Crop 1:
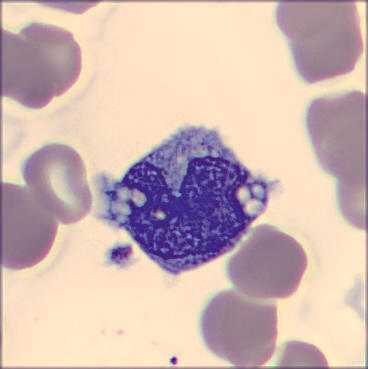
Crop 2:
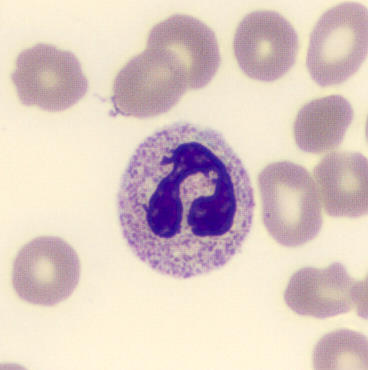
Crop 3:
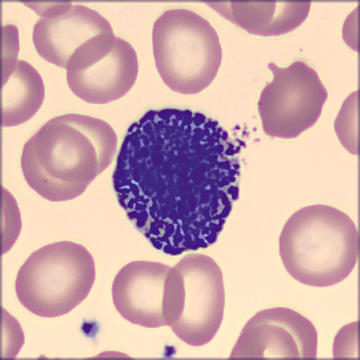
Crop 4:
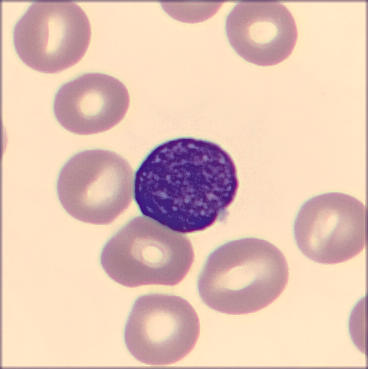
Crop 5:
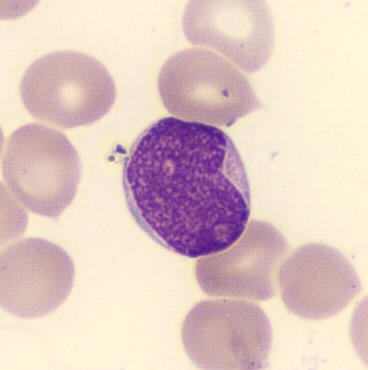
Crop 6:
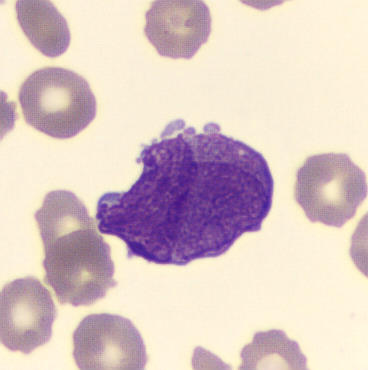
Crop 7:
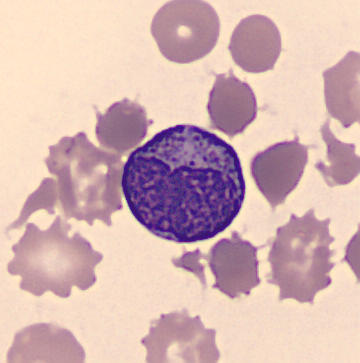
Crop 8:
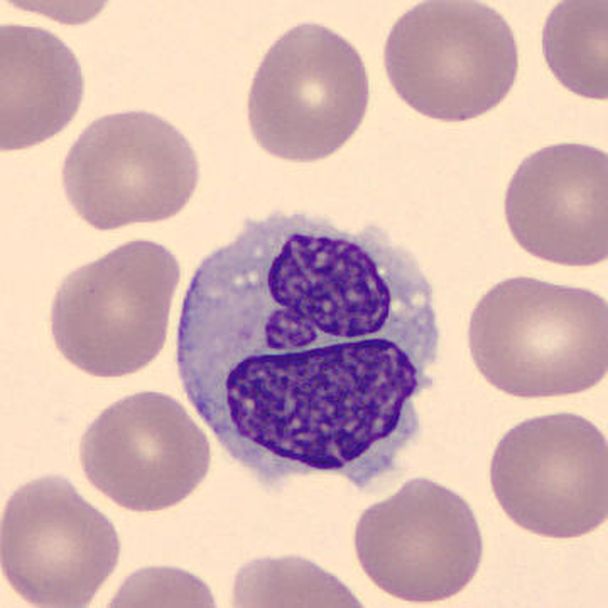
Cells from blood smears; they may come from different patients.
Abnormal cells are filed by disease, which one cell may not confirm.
Crop 1: monocyte
Crop 2: neutrophil
Crop 3: basophil
Crop 4: lymphoblast
Crop 5: undifferentiated blast
Crop 6: acute promyelocytic leukemia (AML-M3) cell
Crop 7: myelocyte
Crop 8: monocyte